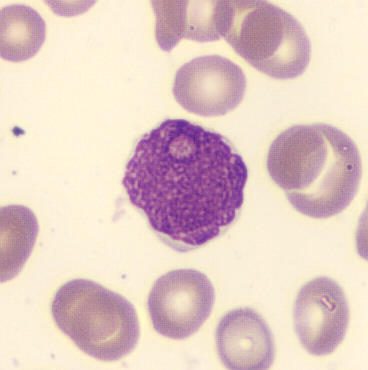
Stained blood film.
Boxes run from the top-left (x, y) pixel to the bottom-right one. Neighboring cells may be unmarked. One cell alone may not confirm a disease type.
Lymphoblast: (121, 115) to (250, 253)